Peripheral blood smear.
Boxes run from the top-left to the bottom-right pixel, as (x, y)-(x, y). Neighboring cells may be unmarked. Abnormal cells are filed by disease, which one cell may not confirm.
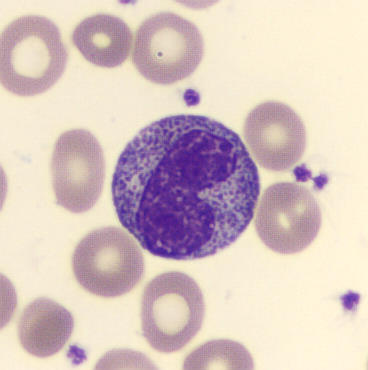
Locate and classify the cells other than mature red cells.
Metamyelocyte: (108, 112)-(261, 263)